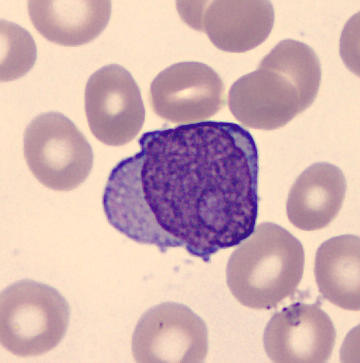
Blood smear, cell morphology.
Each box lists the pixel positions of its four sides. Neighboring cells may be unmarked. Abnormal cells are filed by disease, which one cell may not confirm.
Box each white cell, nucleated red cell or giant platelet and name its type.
Lymphoblast: left=99, top=119, right=260, bottom=260